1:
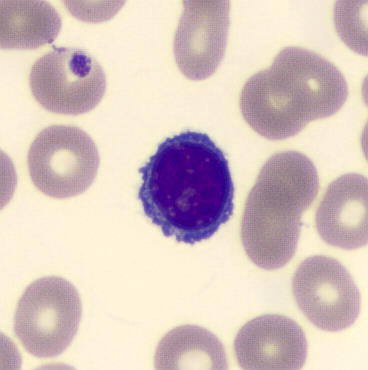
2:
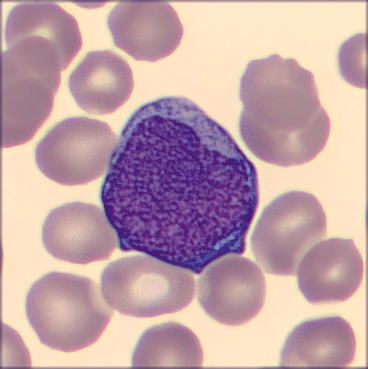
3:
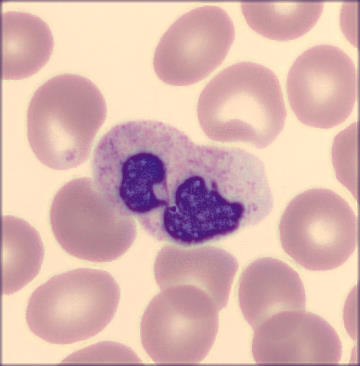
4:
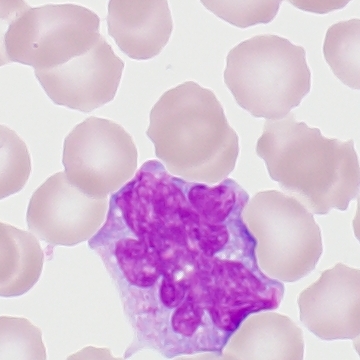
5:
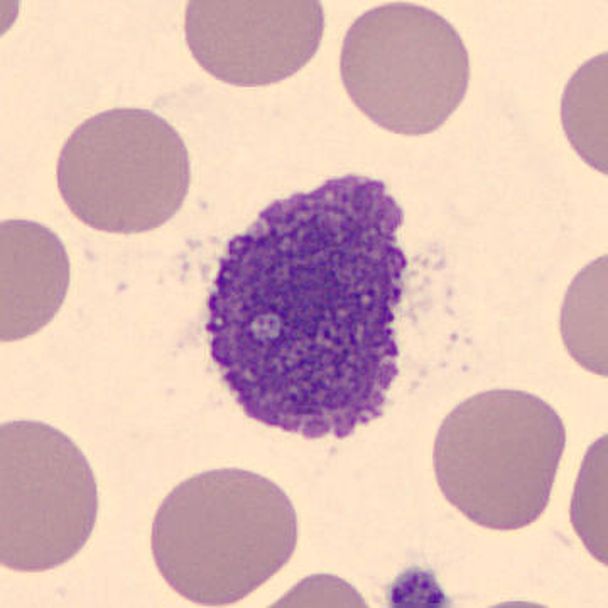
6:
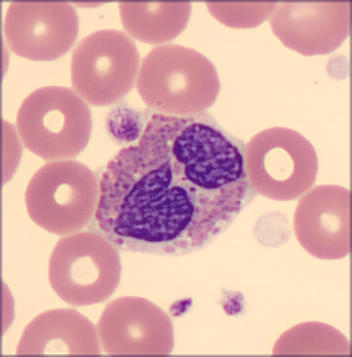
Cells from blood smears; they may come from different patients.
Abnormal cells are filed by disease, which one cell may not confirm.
1: lymphocyte
2: myeloblast
3: neutrophil
4: monocyte
5: lysed cell
6: eosinophil